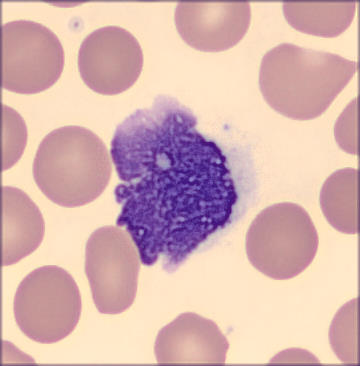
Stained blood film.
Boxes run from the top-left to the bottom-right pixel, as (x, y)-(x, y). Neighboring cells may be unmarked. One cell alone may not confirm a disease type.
Lysed cell: (108, 97)-(256, 273)